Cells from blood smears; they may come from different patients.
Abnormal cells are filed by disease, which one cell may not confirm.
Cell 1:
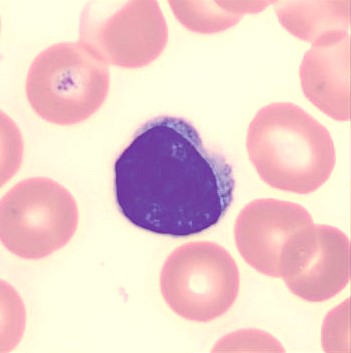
Sézary cell.
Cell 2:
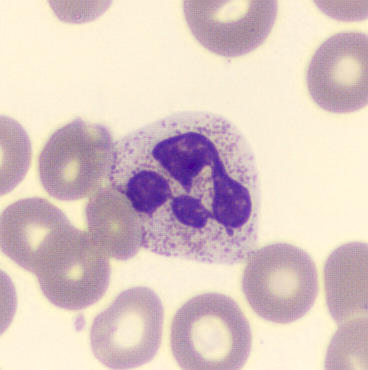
Neutrophil.
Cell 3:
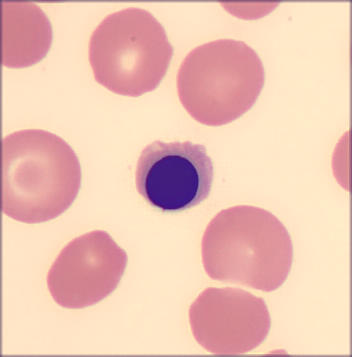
Erythroblast.